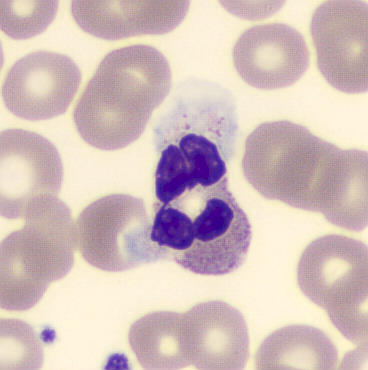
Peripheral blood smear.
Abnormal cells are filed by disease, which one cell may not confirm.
Neutrophil.